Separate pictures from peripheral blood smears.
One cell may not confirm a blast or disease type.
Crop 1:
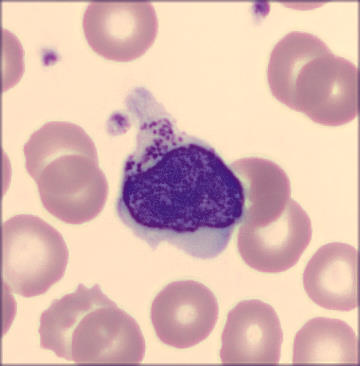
Large granular lymphocyte.
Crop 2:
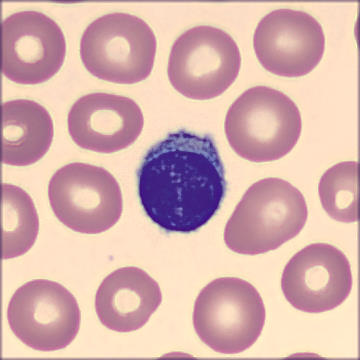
Chronic lymphocytic leukemia cell.